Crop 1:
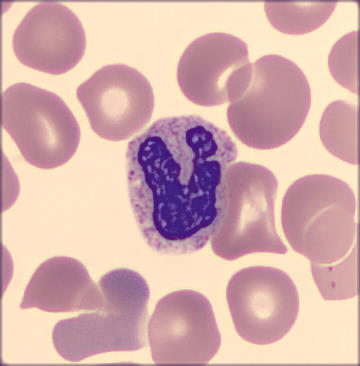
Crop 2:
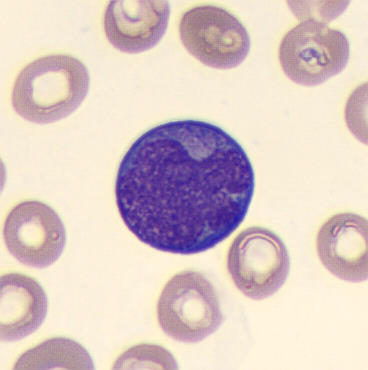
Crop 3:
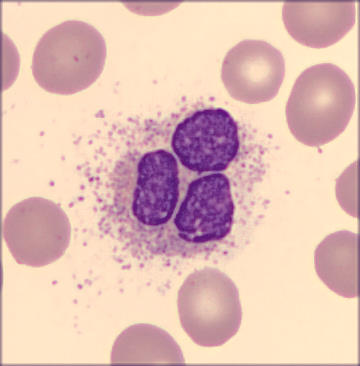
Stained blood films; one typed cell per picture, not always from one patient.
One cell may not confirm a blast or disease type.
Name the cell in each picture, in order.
Crop 1: neutrophil
Crop 2: acute promyelocytic leukemia (AML-M3) cell
Crop 3: lysed cell